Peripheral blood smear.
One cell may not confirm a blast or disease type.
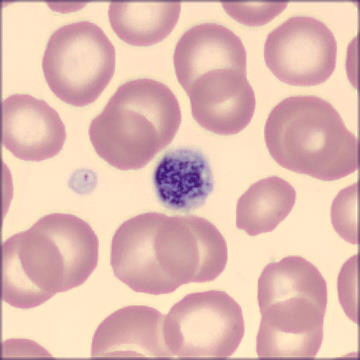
Giant platelet.